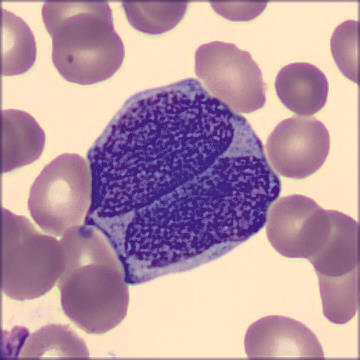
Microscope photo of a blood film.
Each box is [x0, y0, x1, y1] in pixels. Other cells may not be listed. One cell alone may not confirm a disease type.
Acute promyelocytic leukemia (AML-M3) cell: [84, 74, 280, 284]